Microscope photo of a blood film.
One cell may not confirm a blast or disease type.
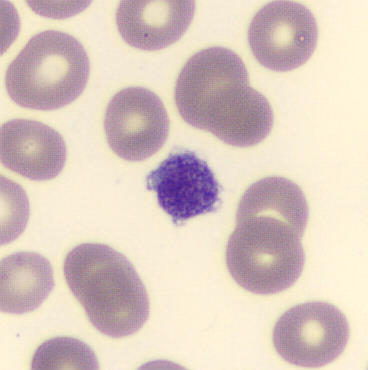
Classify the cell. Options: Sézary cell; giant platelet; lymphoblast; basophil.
The cell is a giant platelet.